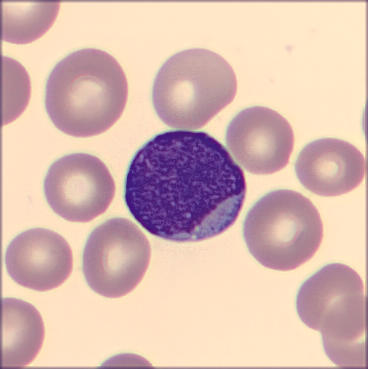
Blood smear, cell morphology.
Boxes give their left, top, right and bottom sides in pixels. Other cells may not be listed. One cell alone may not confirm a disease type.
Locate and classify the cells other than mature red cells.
Undifferentiated blast: left=121, top=128, right=247, bottom=244